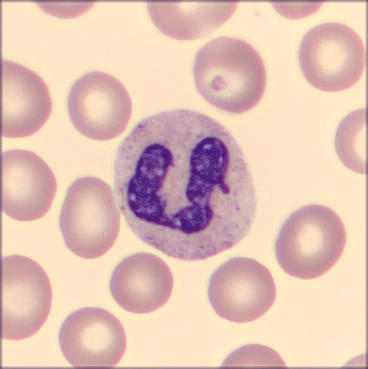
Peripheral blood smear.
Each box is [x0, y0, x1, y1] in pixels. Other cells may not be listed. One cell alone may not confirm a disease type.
[112, 109, 257, 263]: neutrophil